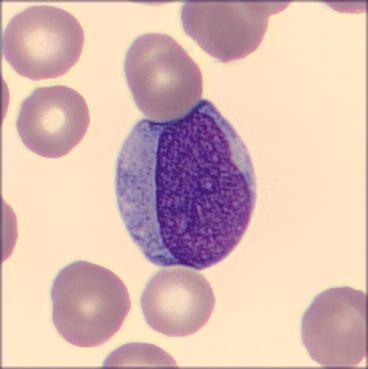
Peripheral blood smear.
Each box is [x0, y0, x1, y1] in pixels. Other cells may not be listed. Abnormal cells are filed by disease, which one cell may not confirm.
[113, 100, 256, 271]: myeloblast